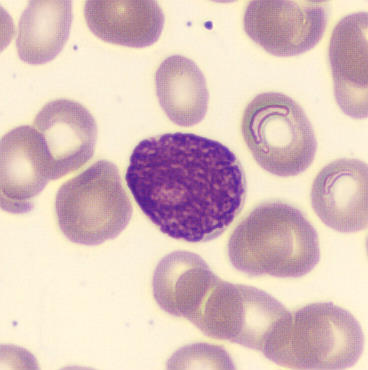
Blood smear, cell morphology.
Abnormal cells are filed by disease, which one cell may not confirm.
This is a lymphoblast.